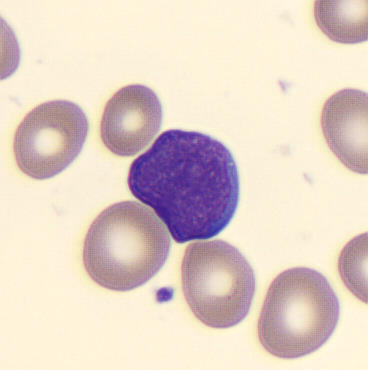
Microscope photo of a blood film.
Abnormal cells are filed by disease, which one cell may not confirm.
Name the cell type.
The cell is a lymphoblast.